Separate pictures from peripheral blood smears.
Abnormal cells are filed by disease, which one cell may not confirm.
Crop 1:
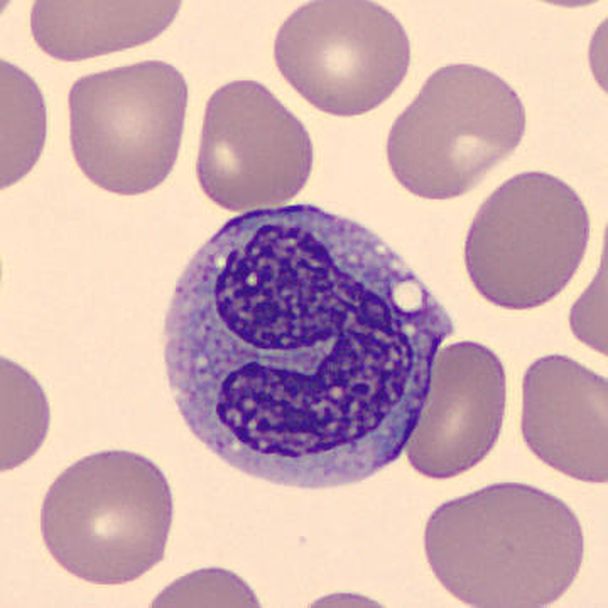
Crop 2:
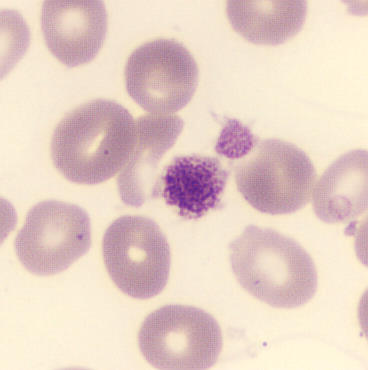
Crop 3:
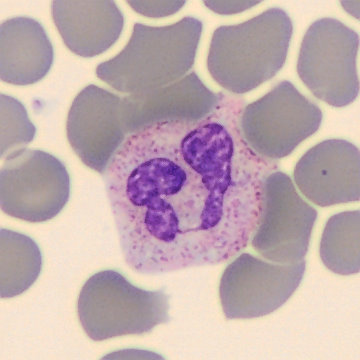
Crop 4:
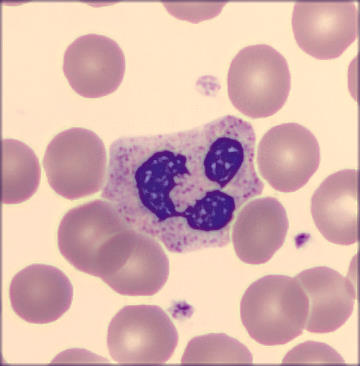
Crop 1: monocyte
Crop 2: giant platelet
Crop 3: neutrophil
Crop 4: neutrophil